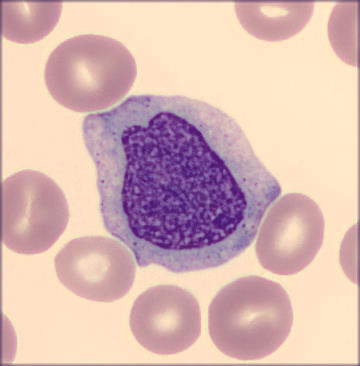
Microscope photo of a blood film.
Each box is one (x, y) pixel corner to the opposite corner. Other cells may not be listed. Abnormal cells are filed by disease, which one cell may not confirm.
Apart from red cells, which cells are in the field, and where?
Monocyte: (84, 92) to (280, 275)